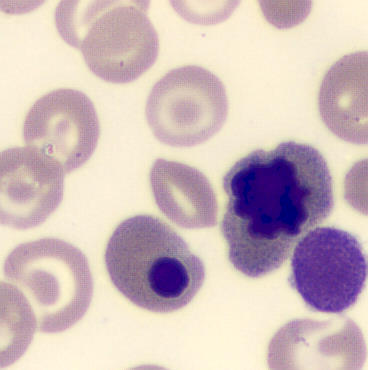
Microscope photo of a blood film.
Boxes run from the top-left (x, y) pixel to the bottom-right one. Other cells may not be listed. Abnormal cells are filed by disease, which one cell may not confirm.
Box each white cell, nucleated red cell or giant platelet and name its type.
Erythroblast: (104, 212) to (205, 314)
Erythroblast: (219, 138) to (335, 277)